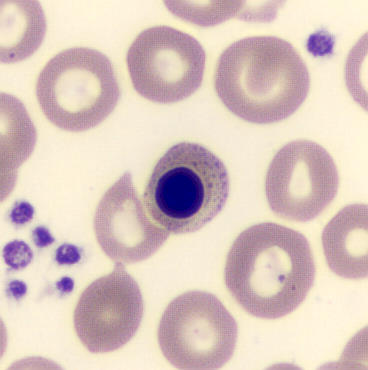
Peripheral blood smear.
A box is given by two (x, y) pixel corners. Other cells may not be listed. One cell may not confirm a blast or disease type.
Erythroblast: (140, 140)-(231, 236)